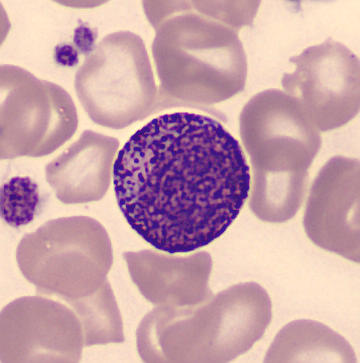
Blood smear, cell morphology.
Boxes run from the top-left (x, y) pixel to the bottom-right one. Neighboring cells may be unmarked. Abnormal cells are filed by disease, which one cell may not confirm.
Myelocyte: (111, 108) to (251, 254)